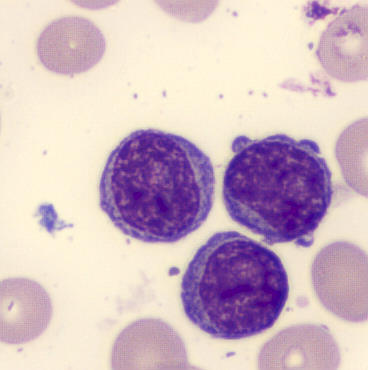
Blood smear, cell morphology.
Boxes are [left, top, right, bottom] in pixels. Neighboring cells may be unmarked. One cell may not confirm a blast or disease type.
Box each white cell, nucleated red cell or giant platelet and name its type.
3 cells are marked: lymphoblast (3).
Lymphoblast: [96, 123, 217, 247]
Lymphoblast: [180, 229, 291, 341]
Lymphoblast: [221, 130, 334, 246]